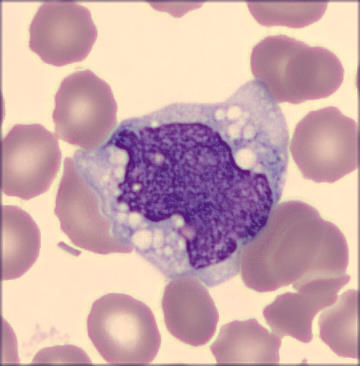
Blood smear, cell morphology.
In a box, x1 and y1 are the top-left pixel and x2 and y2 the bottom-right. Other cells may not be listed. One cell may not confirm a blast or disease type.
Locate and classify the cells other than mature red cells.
Monocyte: x1=60 y1=93 x2=293 y2=288